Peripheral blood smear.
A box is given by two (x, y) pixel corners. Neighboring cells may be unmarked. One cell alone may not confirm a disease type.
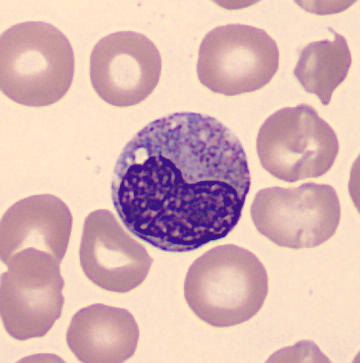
Metamyelocyte: (109, 109)-(252, 256)